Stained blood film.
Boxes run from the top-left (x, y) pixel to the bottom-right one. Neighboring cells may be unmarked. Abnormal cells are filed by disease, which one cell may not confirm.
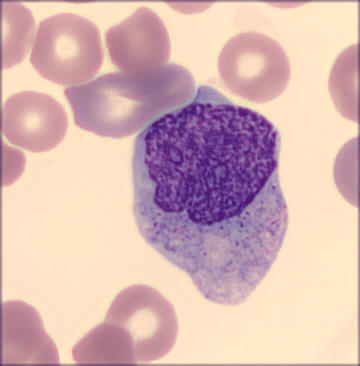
(129, 81) to (288, 306): monocyte